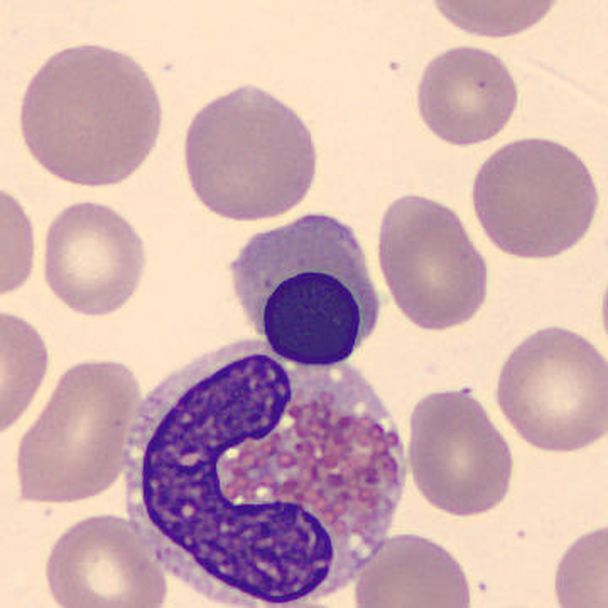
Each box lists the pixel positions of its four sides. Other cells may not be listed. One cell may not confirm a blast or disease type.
Stained blood film.
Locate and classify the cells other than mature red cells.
Eosinophil: left=102, top=354, right=386, bottom=594
Erythroblast: left=231, top=212, right=381, bottom=365